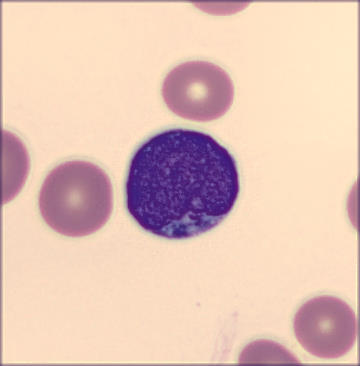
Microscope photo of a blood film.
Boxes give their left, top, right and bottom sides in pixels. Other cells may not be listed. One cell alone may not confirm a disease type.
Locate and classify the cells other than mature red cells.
Lymphoblast: left=123, top=125, right=240, bottom=241